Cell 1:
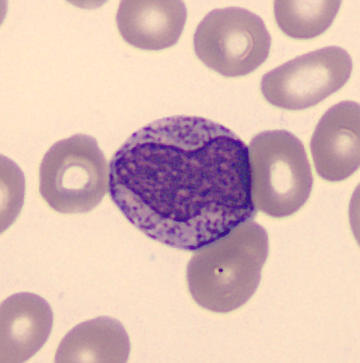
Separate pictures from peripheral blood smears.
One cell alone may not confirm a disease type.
Metamyelocyte.
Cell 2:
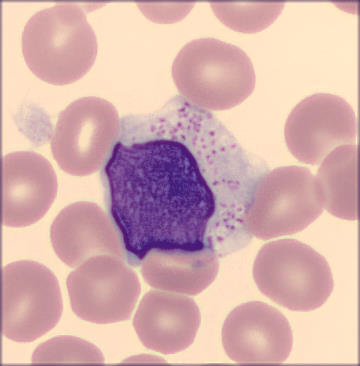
Large granular lymphocyte.